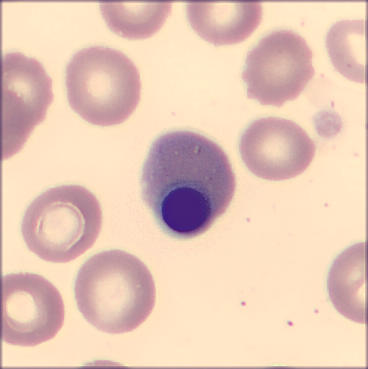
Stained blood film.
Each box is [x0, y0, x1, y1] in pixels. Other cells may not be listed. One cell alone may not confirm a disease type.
Erythroblast: [141, 128, 234, 239]